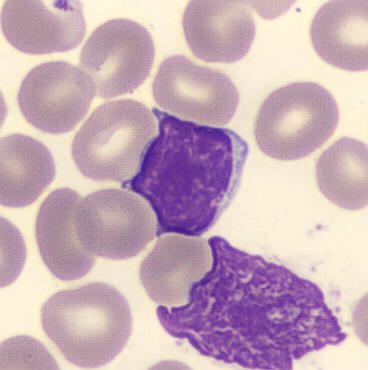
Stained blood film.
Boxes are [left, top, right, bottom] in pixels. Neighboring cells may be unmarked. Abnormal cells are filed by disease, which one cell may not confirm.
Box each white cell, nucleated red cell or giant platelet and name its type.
Chronic lymphocytic leukemia cell: [131, 112, 249, 238]
Lysed cell: [144, 236, 333, 362]